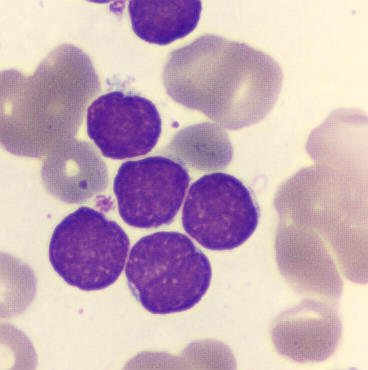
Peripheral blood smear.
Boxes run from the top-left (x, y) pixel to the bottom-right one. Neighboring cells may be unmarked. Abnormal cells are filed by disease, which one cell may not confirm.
5 cells are marked: follicular lymphoma cell (5).
Follicular lymphoma cell: (47, 205) to (129, 290)
Follicular lymphoma cell: (83, 86) to (165, 159)
Follicular lymphoma cell: (112, 155) to (190, 229)
Follicular lymphoma cell: (125, 229) to (212, 314)
Follicular lymphoma cell: (181, 171) to (261, 252)